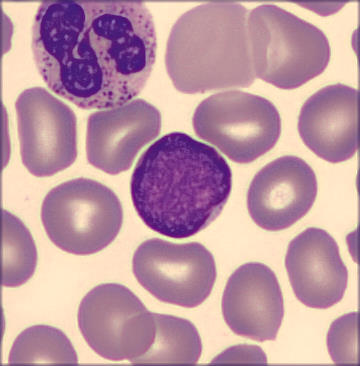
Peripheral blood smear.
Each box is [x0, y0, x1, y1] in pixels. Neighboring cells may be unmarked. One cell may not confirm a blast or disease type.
Neutrophil: [18, 2, 177, 111]
Follicular lymphoma cell: [129, 132, 232, 239]